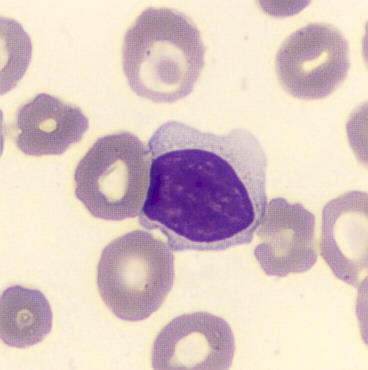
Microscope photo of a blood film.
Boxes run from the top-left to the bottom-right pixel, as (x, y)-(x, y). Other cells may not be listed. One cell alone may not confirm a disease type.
(140, 118)-(267, 254): large granular lymphocyte